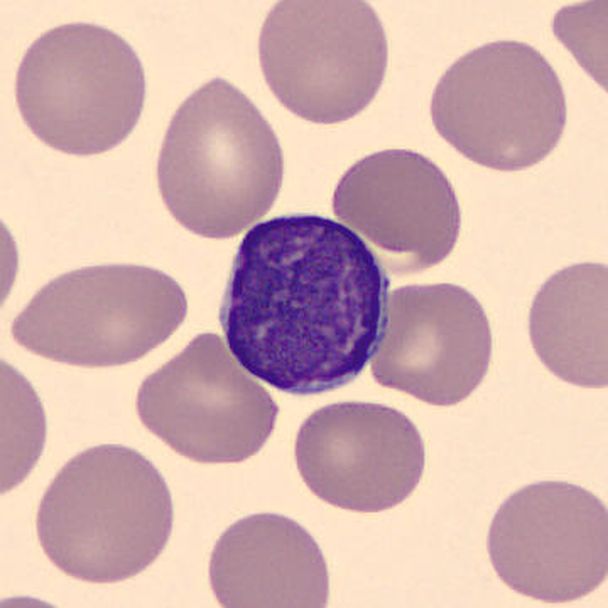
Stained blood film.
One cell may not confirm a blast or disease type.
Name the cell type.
The cell is a chronic lymphocytic leukemia cell.